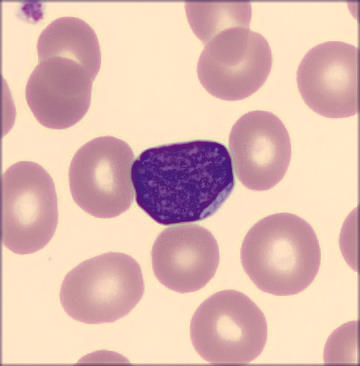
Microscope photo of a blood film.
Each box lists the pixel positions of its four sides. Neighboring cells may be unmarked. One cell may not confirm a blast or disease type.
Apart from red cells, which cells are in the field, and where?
Follicular lymphoma cell: left=129, top=135, right=236, bottom=225